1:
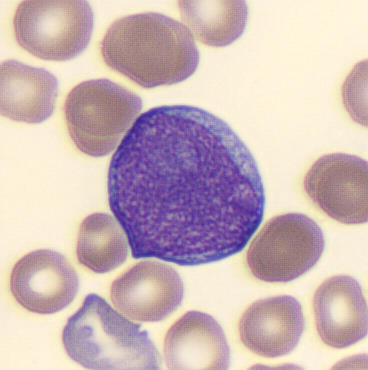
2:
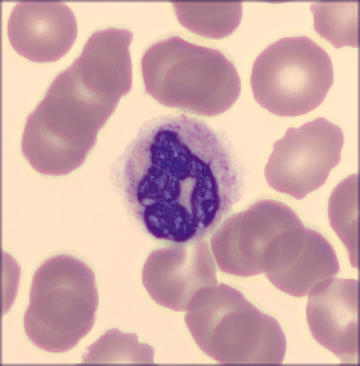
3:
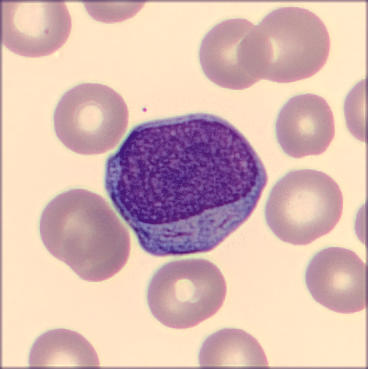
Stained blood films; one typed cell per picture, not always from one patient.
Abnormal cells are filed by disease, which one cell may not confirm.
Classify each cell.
1: myeloblast
2: neutrophil
3: myeloblast